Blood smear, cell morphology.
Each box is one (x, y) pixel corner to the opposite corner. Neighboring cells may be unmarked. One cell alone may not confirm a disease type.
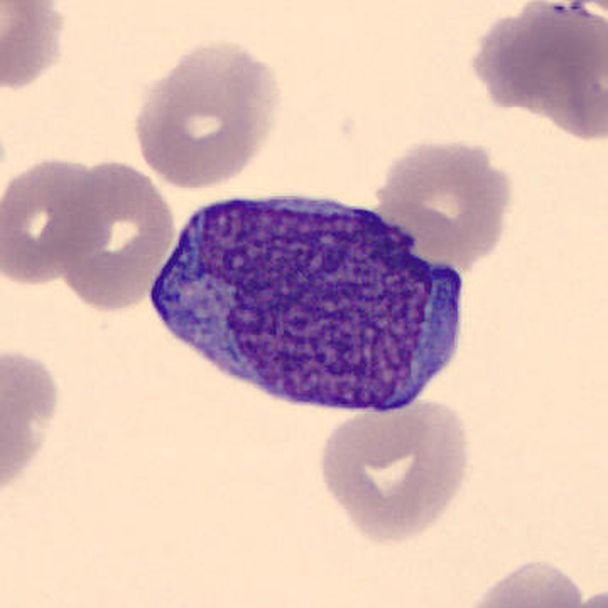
Myeloblast: (150, 188) to (468, 415)